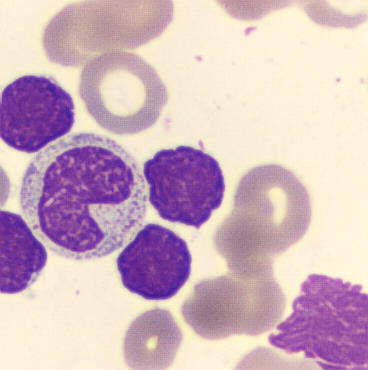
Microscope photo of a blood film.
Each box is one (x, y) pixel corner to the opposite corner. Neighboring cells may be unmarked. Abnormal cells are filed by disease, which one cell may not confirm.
Follicular lymphoma cell: (1, 73) to (75, 151)
Follicular lymphoma cell: (109, 228) to (201, 293)
Follicular lymphoma cell: (142, 143) to (227, 228)
3 cells are marked: follicular lymphoma cell (3).